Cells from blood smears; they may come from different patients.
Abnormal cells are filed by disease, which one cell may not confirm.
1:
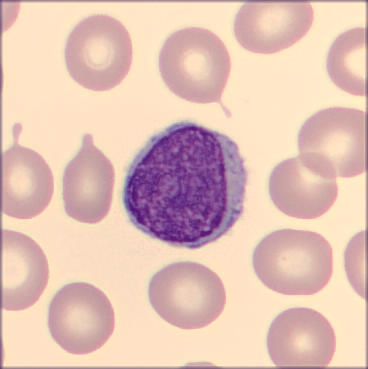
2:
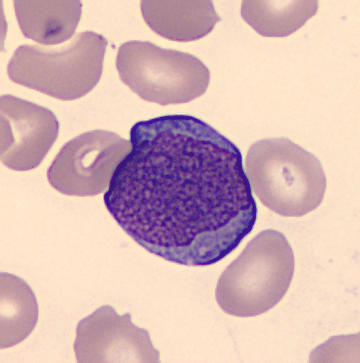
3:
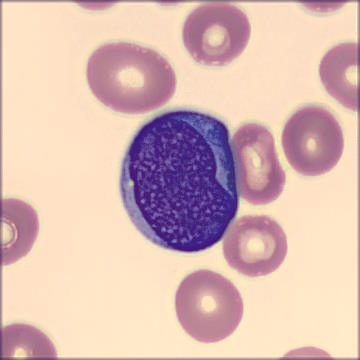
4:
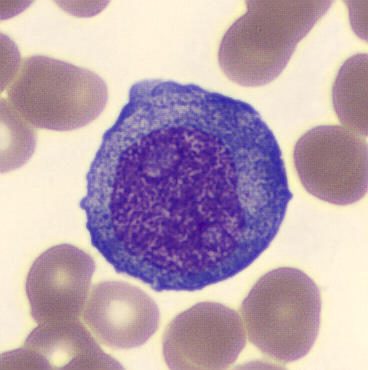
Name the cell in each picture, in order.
1: marginal zone lymphoma cell
2: myeloblast
3: lymphoblast
4: monoblast